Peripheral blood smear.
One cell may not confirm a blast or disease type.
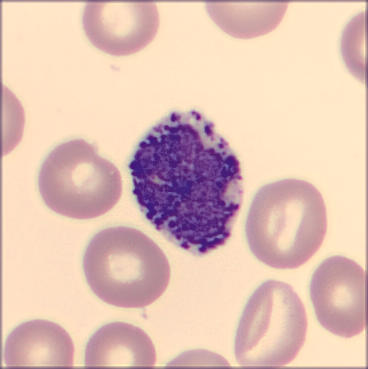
This is a basophil.